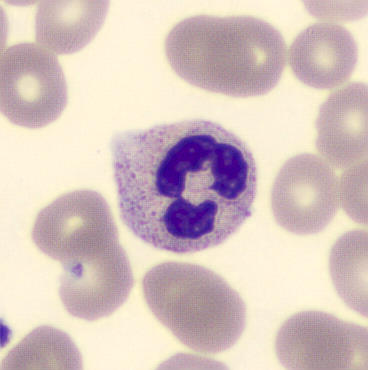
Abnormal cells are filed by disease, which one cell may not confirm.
Peripheral blood smear.
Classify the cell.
This is a neutrophil.